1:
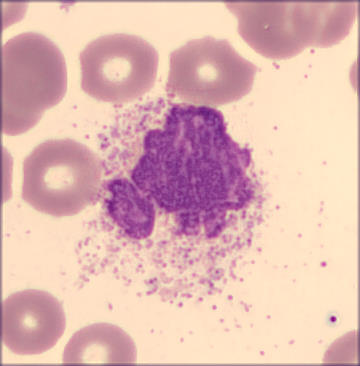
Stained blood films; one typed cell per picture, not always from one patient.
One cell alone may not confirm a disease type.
Lysed cell.
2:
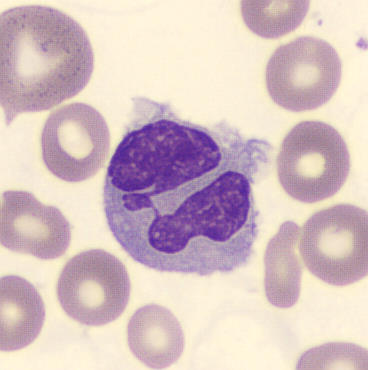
Monocyte.